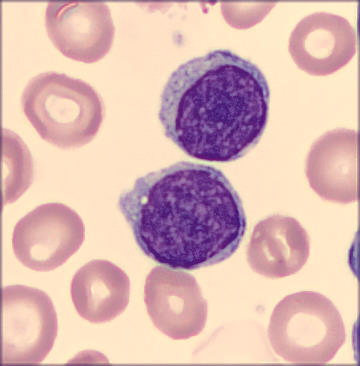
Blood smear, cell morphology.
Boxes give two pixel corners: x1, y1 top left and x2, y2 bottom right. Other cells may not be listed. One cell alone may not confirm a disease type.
x1=120 y1=159 x2=248 y2=271: chronic lymphocytic leukemia cell
x1=158 y1=47 x2=271 y2=164: chronic lymphocytic leukemia cell